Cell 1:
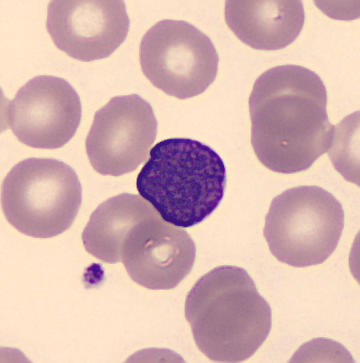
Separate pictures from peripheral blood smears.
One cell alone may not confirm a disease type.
Follicular lymphoma cell.
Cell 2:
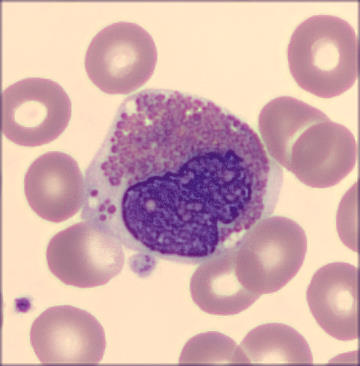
Eosinophil.
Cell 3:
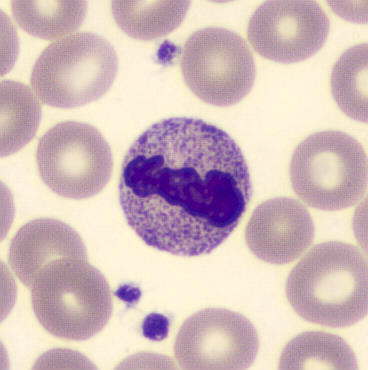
Neutrophil.
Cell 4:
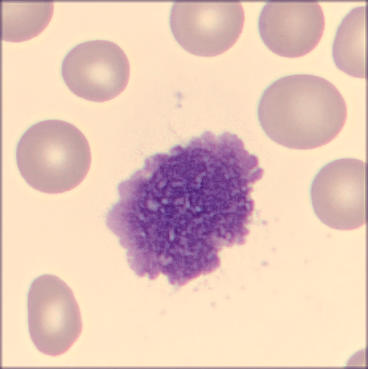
Lysed cell.